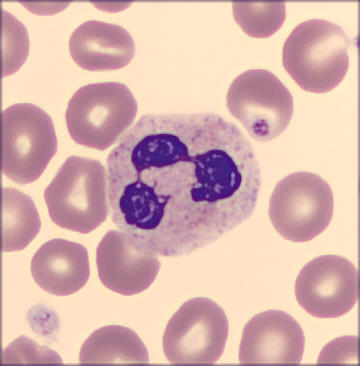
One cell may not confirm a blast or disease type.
Blood smear, cell morphology.
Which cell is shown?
Neutrophil.